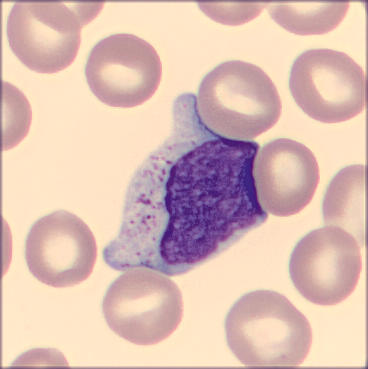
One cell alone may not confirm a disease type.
Stained blood film.
The cell is a large granular lymphocyte.